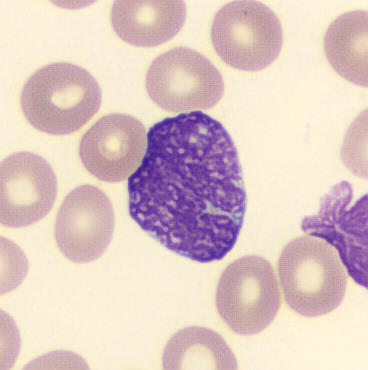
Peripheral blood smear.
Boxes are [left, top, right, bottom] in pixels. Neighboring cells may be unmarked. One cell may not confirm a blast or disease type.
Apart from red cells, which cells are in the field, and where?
Mantle cell lymphoma cell: [125, 109, 251, 265]